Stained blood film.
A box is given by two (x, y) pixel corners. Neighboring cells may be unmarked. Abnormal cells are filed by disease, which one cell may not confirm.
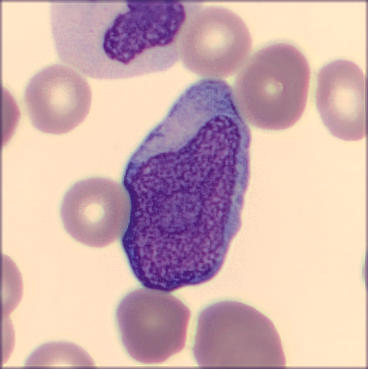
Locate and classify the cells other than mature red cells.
Neutrophil: (40, 0)-(193, 77)
Myeloblast: (114, 79)-(254, 293)